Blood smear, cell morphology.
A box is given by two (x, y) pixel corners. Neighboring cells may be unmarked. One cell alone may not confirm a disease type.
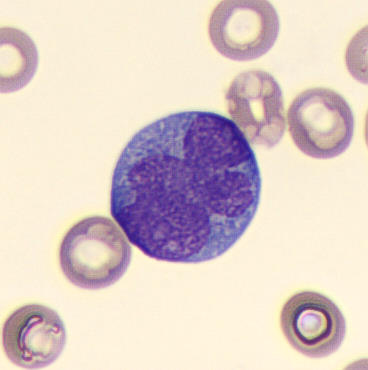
Acute promyelocytic leukemia (AML-M3) cell: (106, 106)-(266, 268)